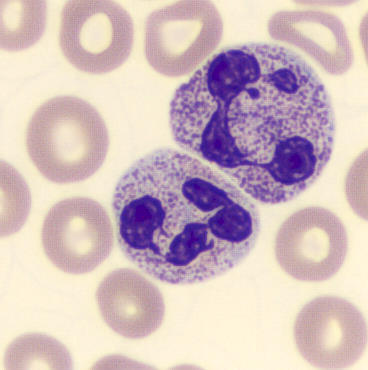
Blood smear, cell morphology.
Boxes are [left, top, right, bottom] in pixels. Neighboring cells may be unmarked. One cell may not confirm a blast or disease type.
Neutrophil: [110, 145, 261, 287]
Neutrophil: [166, 41, 337, 205]